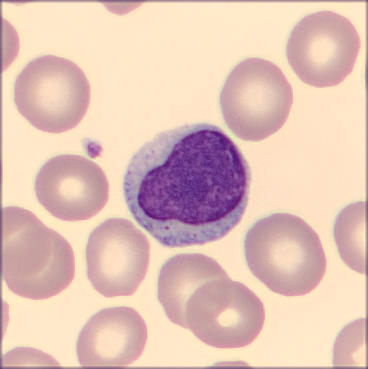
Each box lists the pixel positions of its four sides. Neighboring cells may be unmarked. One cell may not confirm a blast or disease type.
Microscope photo of a blood film.
left=122, top=121, right=251, bottom=249: lymphocyte